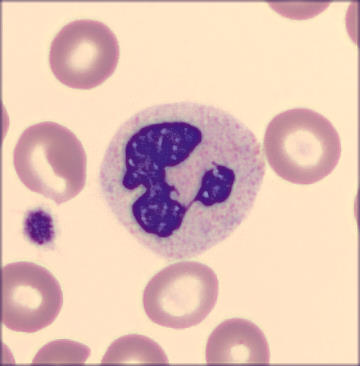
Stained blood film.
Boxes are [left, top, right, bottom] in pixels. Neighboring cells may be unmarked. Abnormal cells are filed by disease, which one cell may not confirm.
Neutrophil: [98, 99, 264, 259]